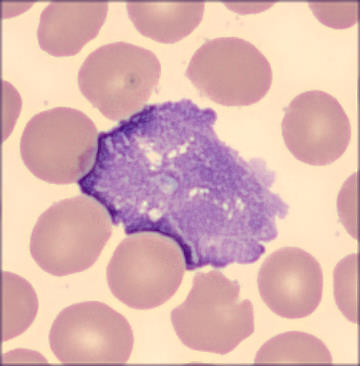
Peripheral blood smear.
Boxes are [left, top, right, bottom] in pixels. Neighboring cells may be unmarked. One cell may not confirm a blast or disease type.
[73, 97, 282, 275]: lysed cell